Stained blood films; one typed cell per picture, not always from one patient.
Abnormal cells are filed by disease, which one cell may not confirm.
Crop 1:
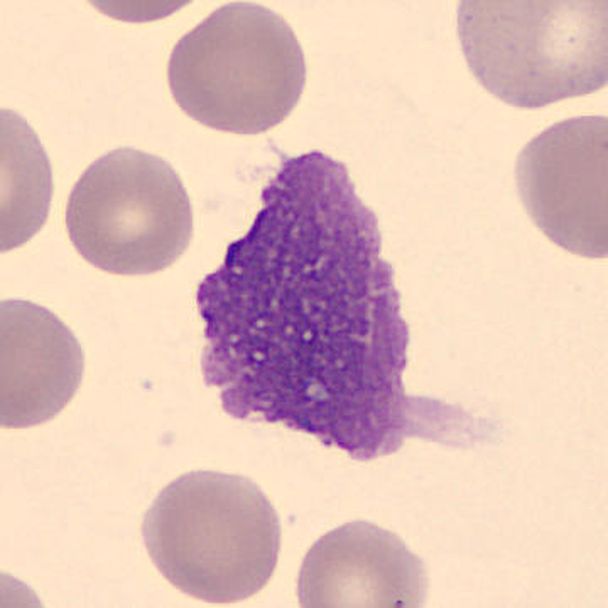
Lysed cell.
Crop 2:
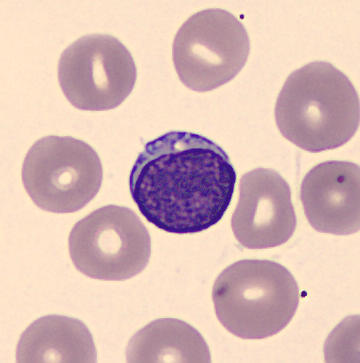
Chronic lymphocytic leukemia cell.
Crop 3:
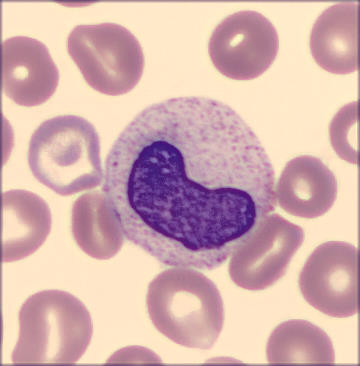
Metamyelocyte.